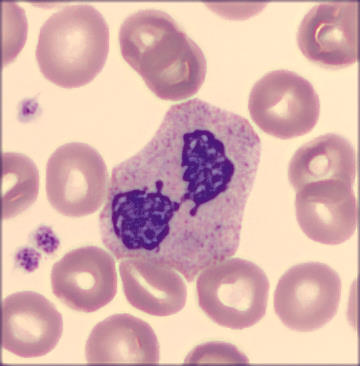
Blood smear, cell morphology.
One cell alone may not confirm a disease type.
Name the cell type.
Neutrophil.